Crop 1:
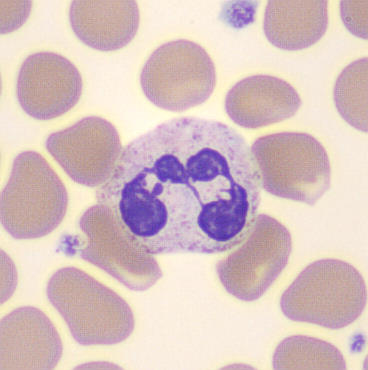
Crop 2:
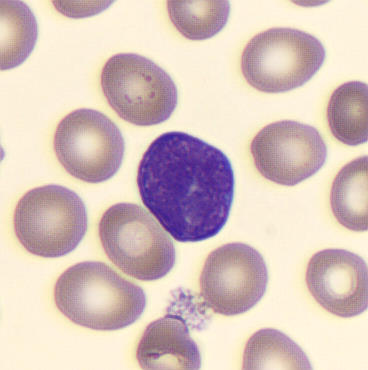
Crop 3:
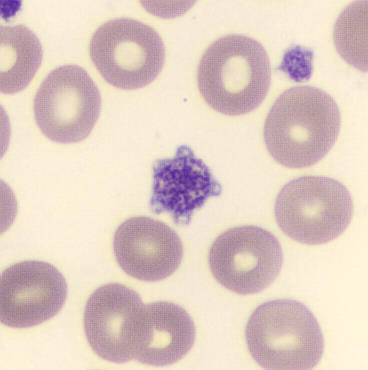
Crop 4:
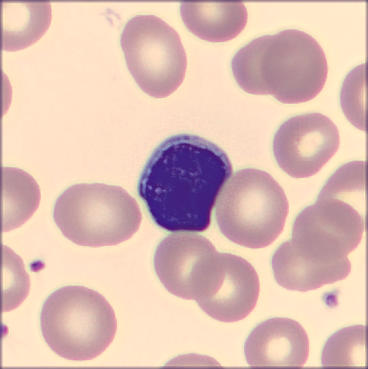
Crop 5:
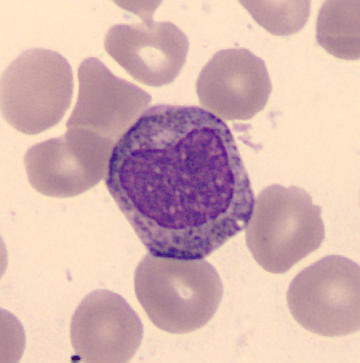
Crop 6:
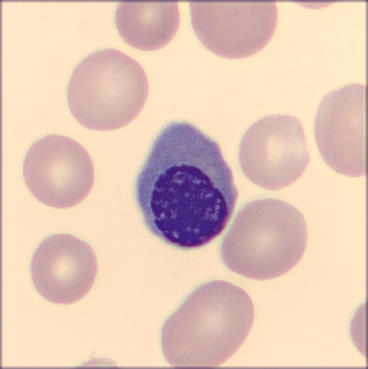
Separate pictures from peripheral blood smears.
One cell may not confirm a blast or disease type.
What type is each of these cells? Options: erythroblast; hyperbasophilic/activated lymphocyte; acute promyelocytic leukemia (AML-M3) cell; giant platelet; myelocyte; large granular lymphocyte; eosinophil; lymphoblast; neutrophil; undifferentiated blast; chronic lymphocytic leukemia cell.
Crop 1: neutrophil
Crop 2: lymphoblast
Crop 3: giant platelet
Crop 4: chronic lymphocytic leukemia cell
Crop 5: myelocyte
Crop 6: erythroblast